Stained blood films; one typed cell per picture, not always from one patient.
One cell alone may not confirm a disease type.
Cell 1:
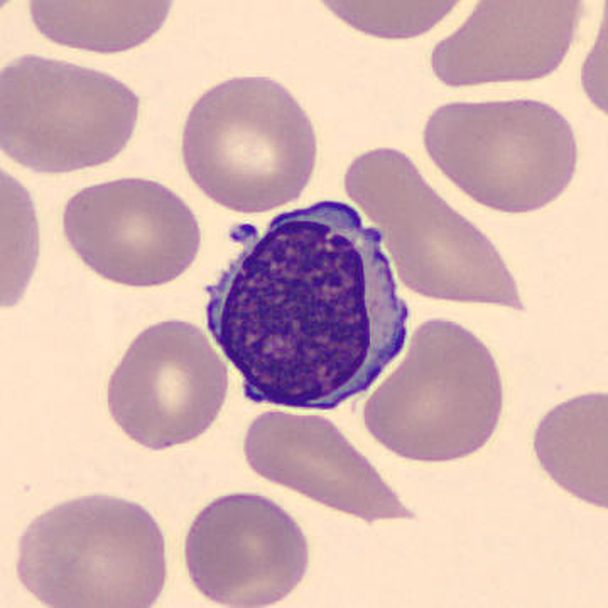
Marginal zone lymphoma cell.
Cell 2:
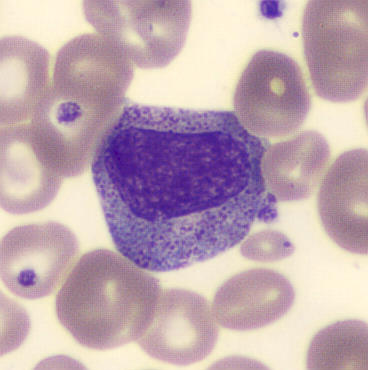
Promyelocyte.
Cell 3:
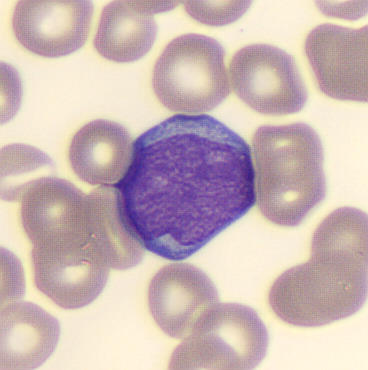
Undifferentiated blast.
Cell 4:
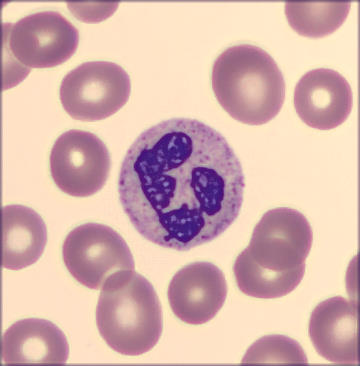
Neutrophil.